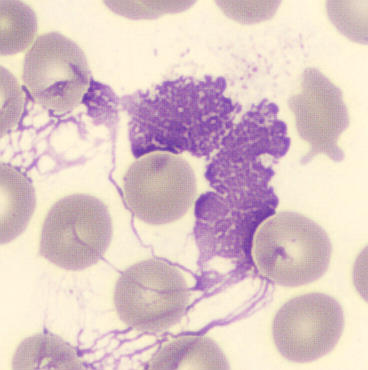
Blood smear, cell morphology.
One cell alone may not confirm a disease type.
This is a lysed cell.